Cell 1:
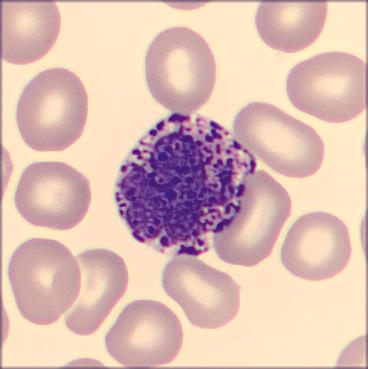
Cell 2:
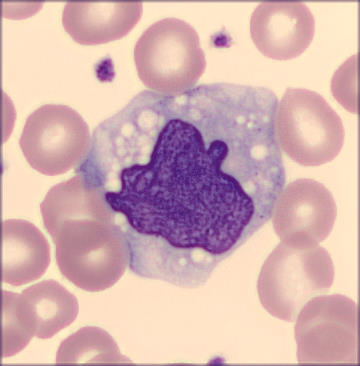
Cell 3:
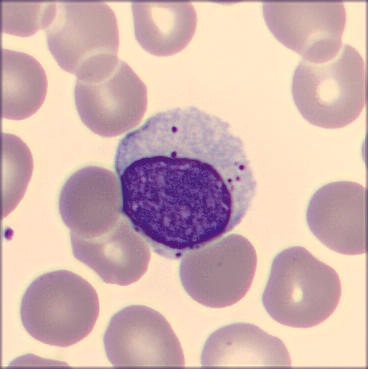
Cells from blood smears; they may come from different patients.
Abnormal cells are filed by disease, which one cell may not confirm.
Cell 1: basophil
Cell 2: monocyte
Cell 3: large granular lymphocyte